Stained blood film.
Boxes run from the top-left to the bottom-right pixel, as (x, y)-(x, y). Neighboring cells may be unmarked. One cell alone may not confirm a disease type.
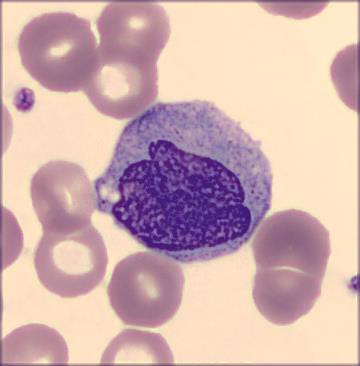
(94, 99)-(273, 266): monocyte